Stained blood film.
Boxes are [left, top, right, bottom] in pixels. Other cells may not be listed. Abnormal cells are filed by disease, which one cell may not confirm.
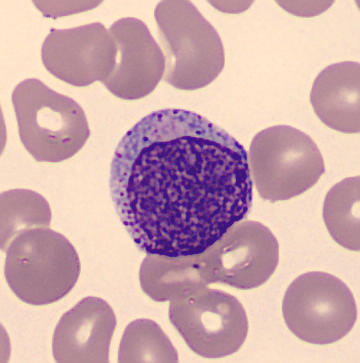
[108, 109, 254, 259]: myelocyte